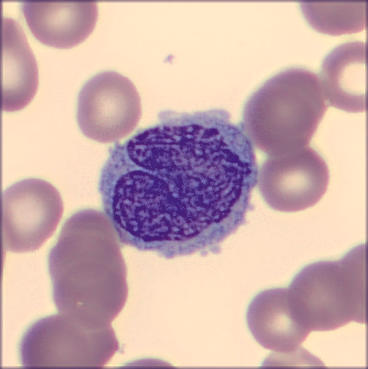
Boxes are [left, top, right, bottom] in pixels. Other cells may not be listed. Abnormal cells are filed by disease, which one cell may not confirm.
Blood smear, cell morphology.
Monocyte: [98, 106, 259, 260]